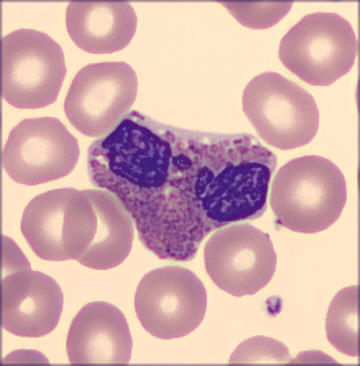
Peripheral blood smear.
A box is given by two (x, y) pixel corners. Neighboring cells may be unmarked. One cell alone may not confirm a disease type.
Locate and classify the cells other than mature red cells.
Eosinophil: (86, 107)-(273, 261)